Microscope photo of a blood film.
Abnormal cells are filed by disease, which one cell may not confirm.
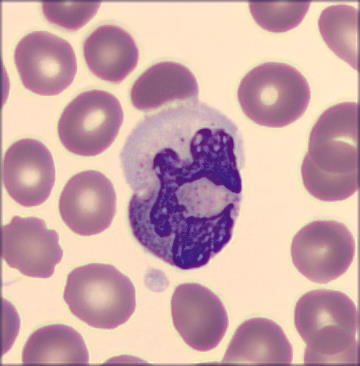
Neutrophil.